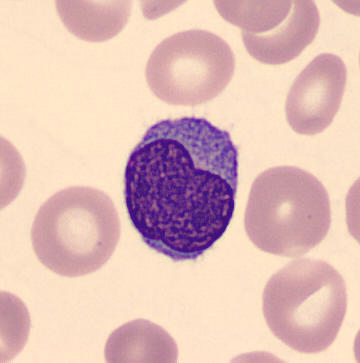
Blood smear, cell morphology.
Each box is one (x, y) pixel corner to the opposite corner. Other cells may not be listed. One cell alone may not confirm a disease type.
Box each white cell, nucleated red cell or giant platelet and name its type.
Marginal zone lymphoma cell: (122, 115) to (240, 263)